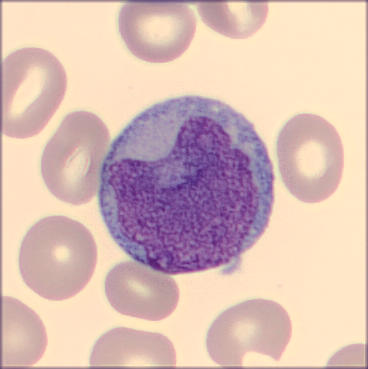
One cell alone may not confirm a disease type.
Peripheral blood smear.
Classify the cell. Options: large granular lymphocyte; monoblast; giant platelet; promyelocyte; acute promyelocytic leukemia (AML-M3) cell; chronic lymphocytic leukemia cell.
This is a monoblast.